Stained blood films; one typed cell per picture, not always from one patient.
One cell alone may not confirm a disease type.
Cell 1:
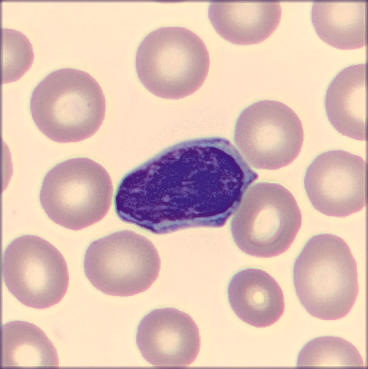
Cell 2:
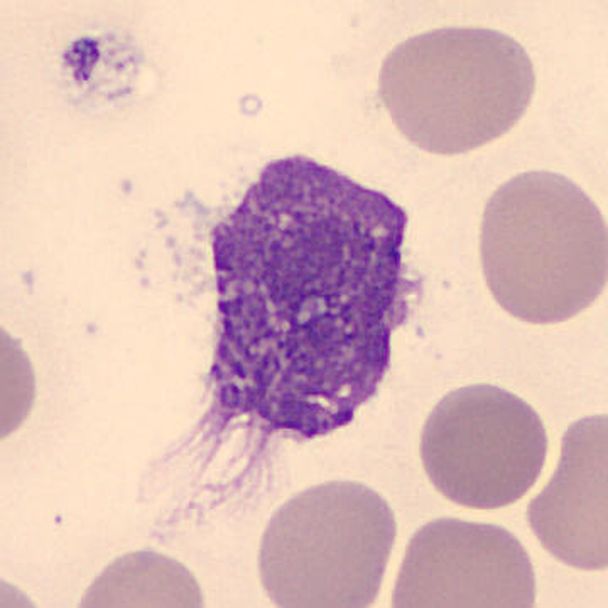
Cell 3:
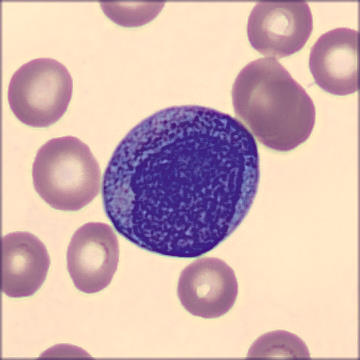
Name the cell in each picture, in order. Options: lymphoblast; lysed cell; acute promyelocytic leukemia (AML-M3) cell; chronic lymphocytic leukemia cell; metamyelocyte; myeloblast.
Cell 1: chronic lymphocytic leukemia cell
Cell 2: lysed cell
Cell 3: acute promyelocytic leukemia (AML-M3) cell